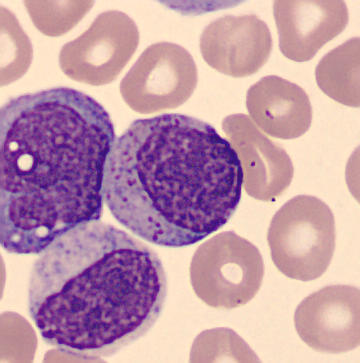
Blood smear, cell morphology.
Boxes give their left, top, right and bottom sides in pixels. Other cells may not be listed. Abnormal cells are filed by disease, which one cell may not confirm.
left=103, top=111, right=242, bottom=250: myelocyte